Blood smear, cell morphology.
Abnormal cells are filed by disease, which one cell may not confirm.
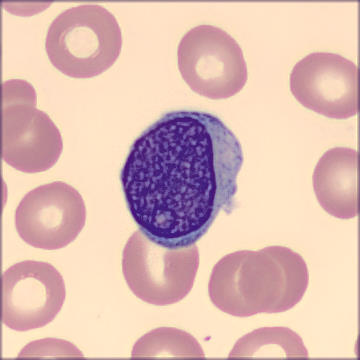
Classified as an undifferentiated blast.